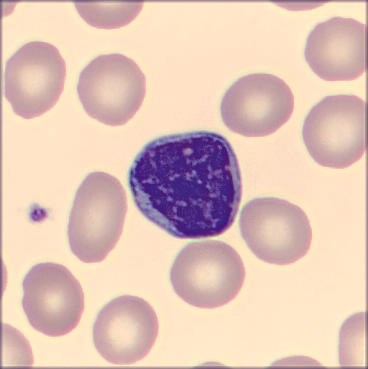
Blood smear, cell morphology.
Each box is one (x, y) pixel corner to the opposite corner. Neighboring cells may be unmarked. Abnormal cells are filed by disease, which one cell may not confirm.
Chronic lymphocytic leukemia cell: (127, 128) to (243, 240)